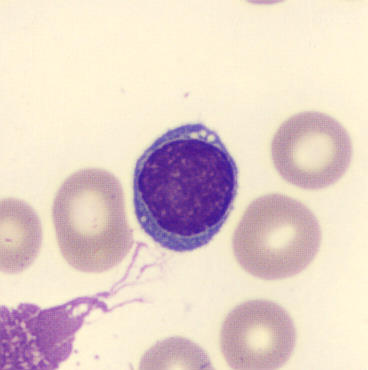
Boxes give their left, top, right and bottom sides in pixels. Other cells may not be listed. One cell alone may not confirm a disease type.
Blood smear, cell morphology.
Lymphocyte: left=129, top=120, right=241, bottom=252